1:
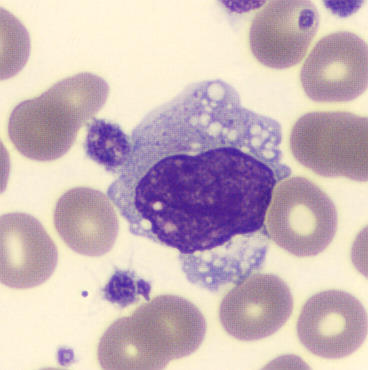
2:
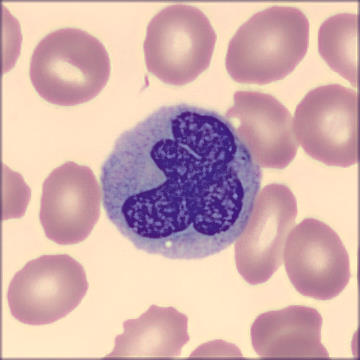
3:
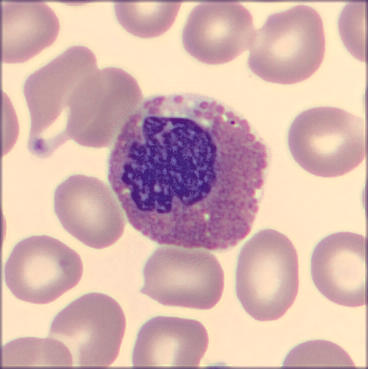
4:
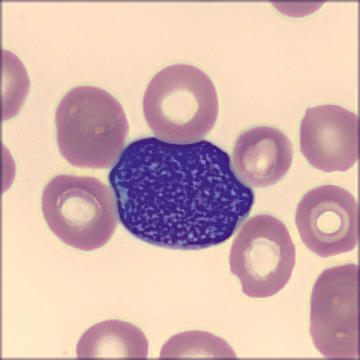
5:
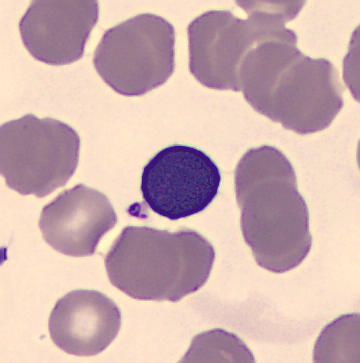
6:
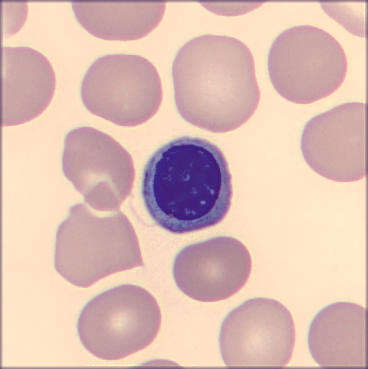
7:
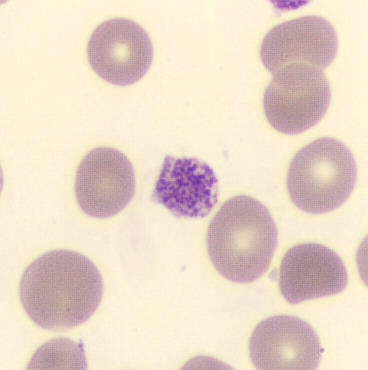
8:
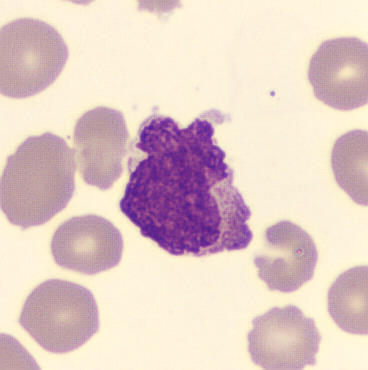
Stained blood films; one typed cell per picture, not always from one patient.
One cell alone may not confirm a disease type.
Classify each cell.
1: monocyte
2: monocyte
3: eosinophil
4: undifferentiated blast
5: lymphocyte
6: erythroblast
7: giant platelet
8: acute promyelocytic leukemia (AML-M3) cell